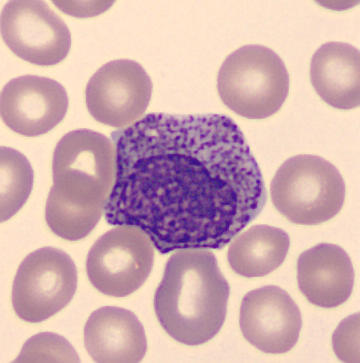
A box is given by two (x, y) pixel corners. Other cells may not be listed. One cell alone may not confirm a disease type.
Blood smear, cell morphology.
Myelocyte: (101, 107)-(266, 255)